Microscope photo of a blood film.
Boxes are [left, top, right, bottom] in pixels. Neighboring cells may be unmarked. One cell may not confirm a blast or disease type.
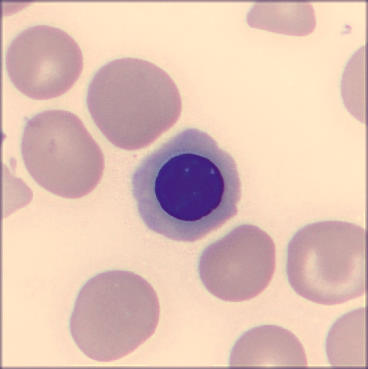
[131, 126, 241, 242]: erythroblast